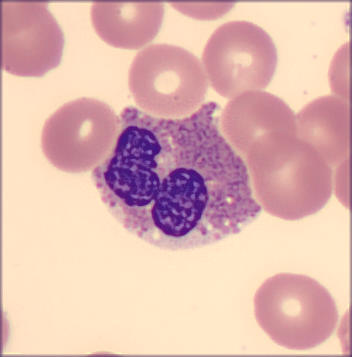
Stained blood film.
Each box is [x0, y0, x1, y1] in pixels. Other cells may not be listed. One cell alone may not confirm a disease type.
Eosinophil: [92, 99, 258, 252]